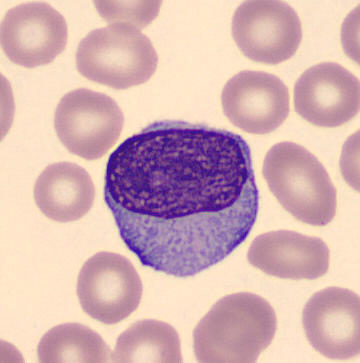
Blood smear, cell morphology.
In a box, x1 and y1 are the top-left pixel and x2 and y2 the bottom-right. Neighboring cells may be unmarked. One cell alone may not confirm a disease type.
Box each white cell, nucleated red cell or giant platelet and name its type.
Hyperbasophilic/activated lymphocyte: x1=102 y1=114 x2=261 y2=278